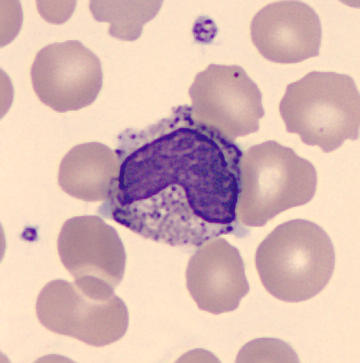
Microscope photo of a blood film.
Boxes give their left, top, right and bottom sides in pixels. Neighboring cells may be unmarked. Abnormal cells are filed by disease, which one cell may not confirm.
left=100, top=103, right=244, bottom=250: metamyelocyte